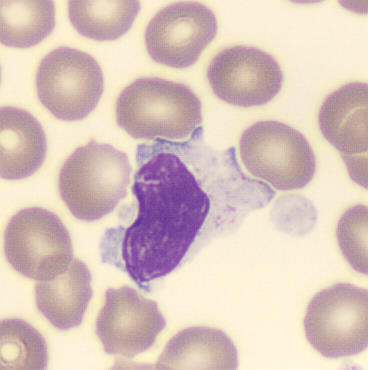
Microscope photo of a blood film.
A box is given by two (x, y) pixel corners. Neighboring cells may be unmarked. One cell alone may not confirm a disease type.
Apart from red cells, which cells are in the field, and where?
Large granular lymphocyte: (98, 135)-(273, 293)